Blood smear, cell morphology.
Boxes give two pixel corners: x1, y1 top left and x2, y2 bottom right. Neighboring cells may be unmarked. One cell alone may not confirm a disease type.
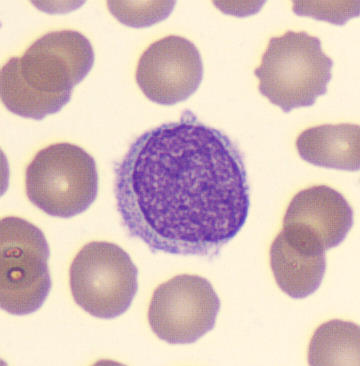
Mantle cell lymphoma cell: x1=111 y1=110 x2=253 y2=260